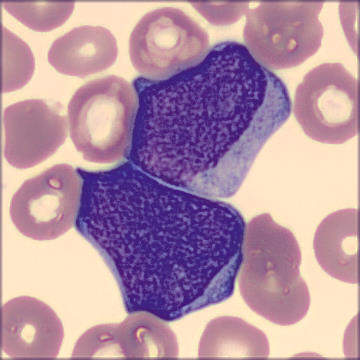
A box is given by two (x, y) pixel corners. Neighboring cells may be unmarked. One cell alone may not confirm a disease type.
Peripheral blood smear.
Undifferentiated blast: (73, 158)-(248, 321)
Undifferentiated blast: (126, 39)-(290, 200)